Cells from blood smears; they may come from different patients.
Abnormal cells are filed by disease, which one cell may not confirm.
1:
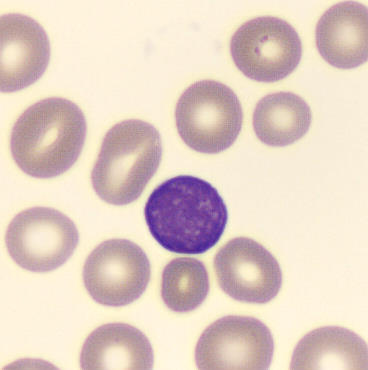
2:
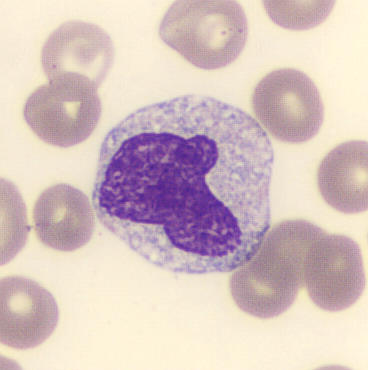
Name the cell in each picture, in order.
1: follicular lymphoma cell
2: monocyte